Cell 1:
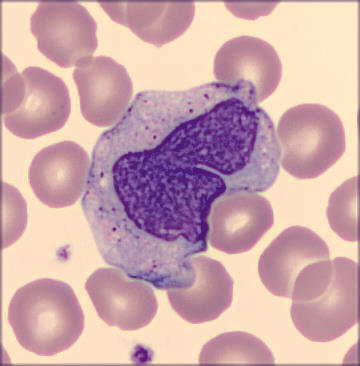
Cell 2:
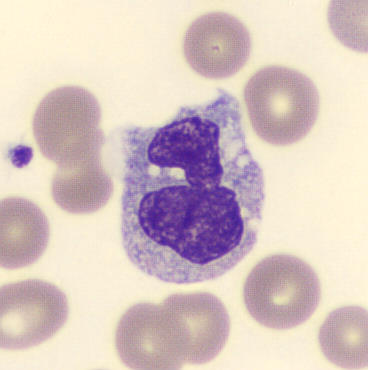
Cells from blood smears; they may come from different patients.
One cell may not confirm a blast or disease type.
Cell 1: monocyte
Cell 2: monocyte